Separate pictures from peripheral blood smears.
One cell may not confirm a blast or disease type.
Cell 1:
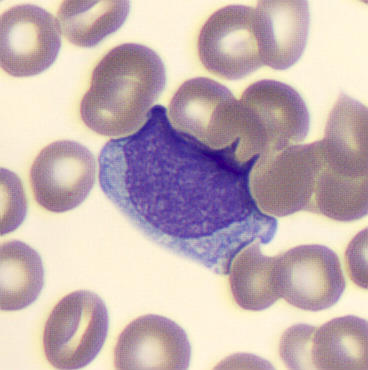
Myeloblast.
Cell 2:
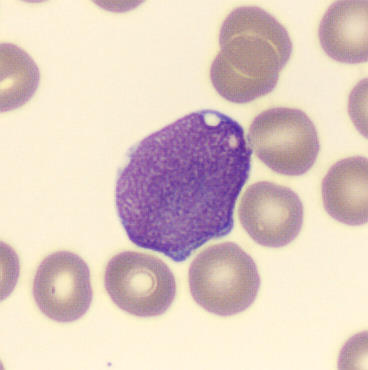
Undifferentiated blast.
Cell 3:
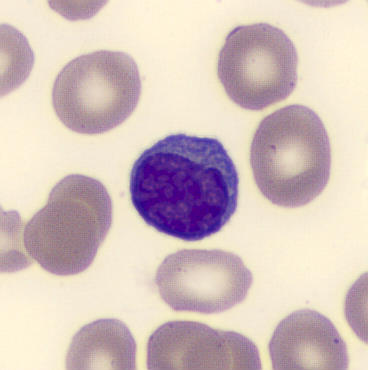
Lymphocyte.
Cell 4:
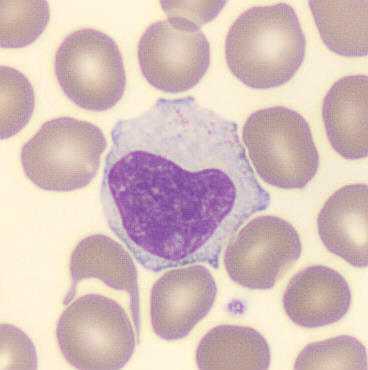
Large granular lymphocyte.
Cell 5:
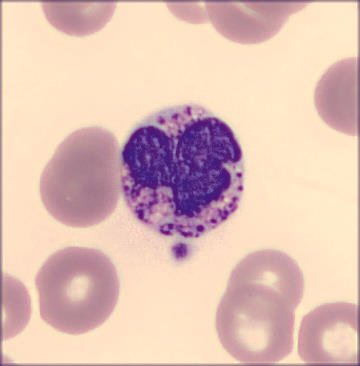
Basophil.
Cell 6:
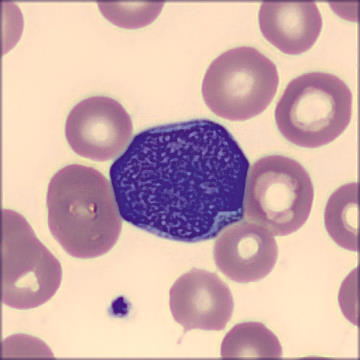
Undifferentiated blast.